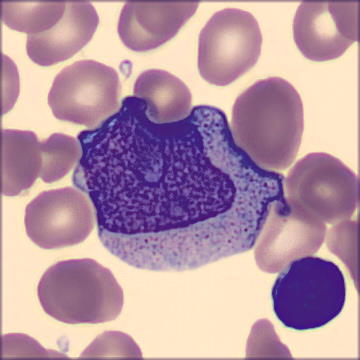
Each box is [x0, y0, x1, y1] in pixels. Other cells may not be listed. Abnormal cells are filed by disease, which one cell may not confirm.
Stained blood film.
Acute promyelocytic leukemia (AML-M3) cell: [71, 96, 283, 273]